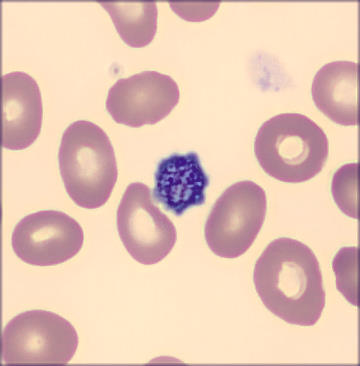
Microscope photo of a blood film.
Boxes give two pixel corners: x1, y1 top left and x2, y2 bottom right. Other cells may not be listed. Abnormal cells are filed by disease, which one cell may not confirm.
x1=153 y1=152 x2=209 y2=214: giant platelet